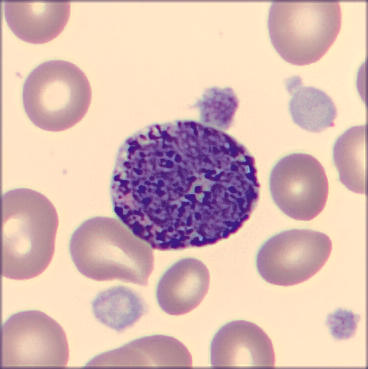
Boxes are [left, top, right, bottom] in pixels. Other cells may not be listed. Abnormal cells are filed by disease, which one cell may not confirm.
Microscope photo of a blood film.
[107, 118, 261, 252]: basophil